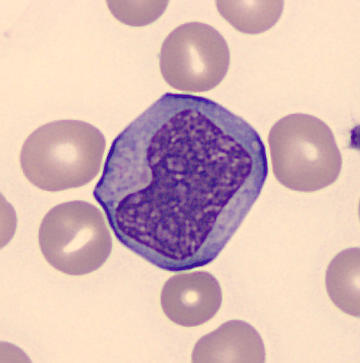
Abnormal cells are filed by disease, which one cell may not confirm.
Blood smear, cell morphology.
The cell is a hyperbasophilic/activated lymphocyte.